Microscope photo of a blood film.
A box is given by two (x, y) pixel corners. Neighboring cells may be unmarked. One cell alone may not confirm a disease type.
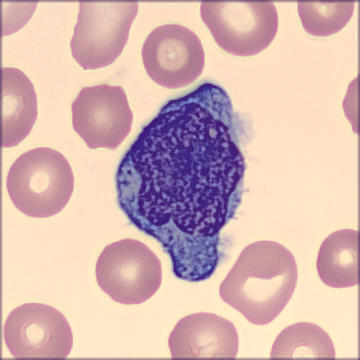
(114, 80)-(250, 284): lymphoblast